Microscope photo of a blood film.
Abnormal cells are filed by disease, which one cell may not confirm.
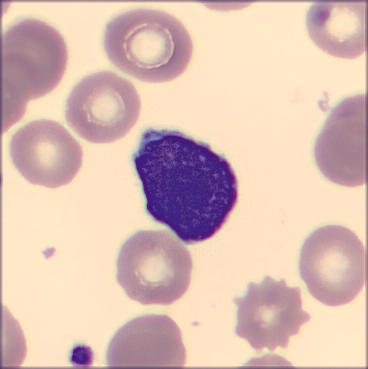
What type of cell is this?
Lymphoblast.